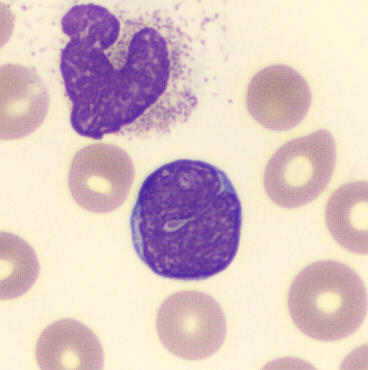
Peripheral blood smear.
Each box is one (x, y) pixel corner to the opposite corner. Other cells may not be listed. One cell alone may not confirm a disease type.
Lysed cell: (18, 3) to (190, 128)
Mantle cell lymphoma cell: (129, 154) to (245, 282)